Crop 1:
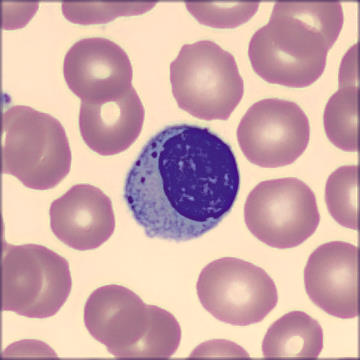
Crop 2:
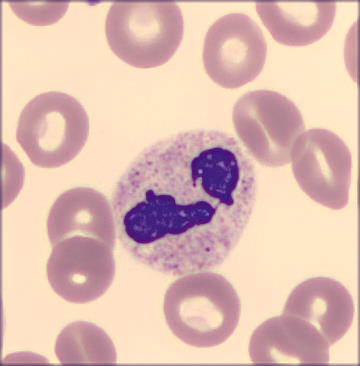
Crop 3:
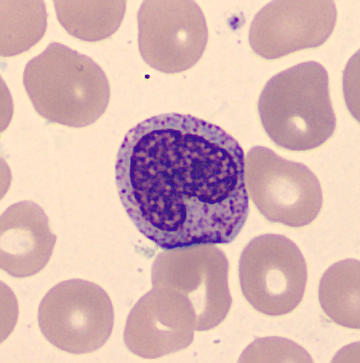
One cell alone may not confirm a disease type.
Separate pictures from peripheral blood smears.
Crop 1: large granular lymphocyte
Crop 2: neutrophil
Crop 3: metamyelocyte